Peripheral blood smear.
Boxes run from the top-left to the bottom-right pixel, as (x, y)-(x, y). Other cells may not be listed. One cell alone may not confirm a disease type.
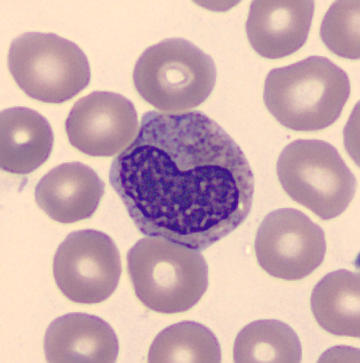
Metamyelocyte: (109, 105)-(255, 253)